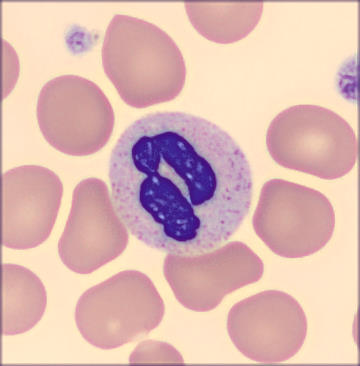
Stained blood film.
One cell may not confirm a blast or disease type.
Classified as a neutrophil.